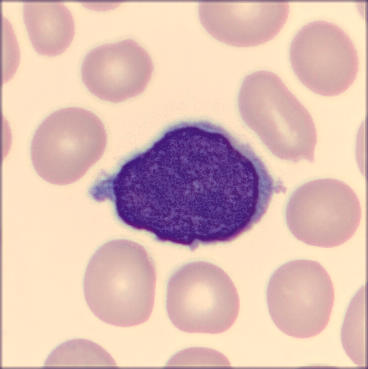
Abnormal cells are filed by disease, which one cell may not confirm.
Stained blood film.
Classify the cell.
Sézary cell.